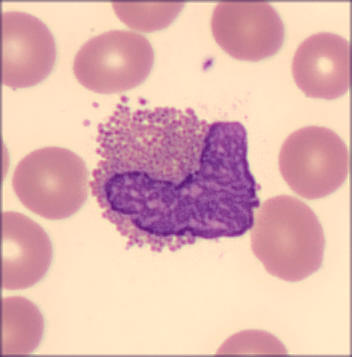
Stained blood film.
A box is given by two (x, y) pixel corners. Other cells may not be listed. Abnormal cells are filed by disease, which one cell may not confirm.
(89, 97)-(259, 252): eosinophil